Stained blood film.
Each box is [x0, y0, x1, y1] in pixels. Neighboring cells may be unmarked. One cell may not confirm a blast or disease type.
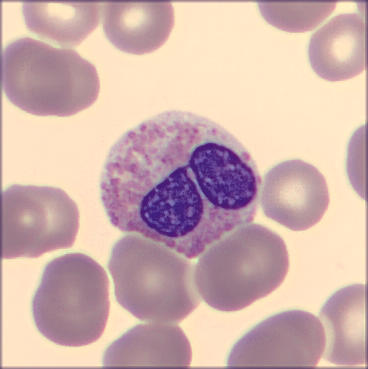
[99, 106, 260, 260]: eosinophil